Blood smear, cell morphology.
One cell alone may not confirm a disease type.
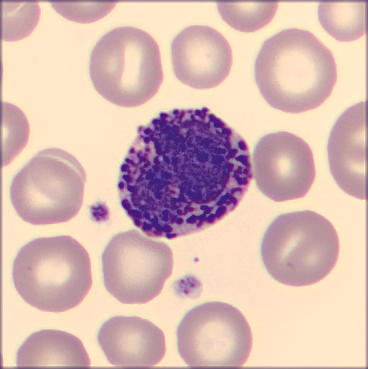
Basophil.